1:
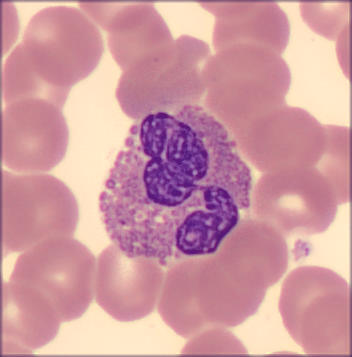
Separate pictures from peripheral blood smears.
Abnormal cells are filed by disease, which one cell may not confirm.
Eosinophil.
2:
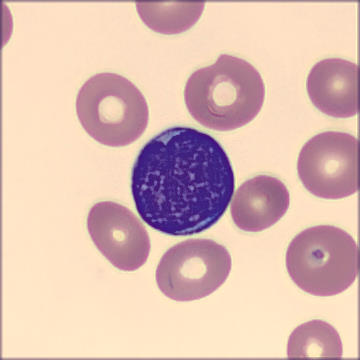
Lymphoblast.
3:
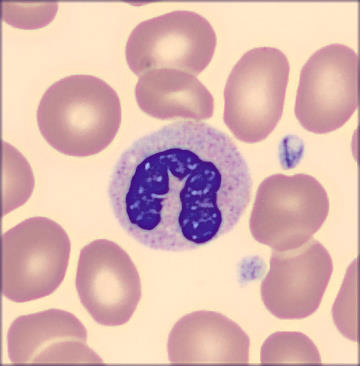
Neutrophil.
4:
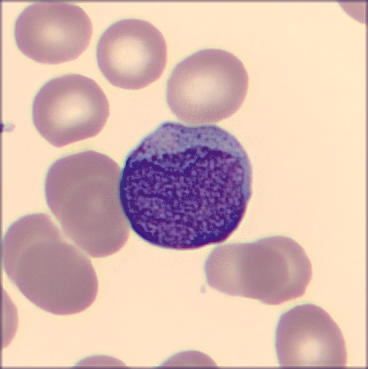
Myeloblast.
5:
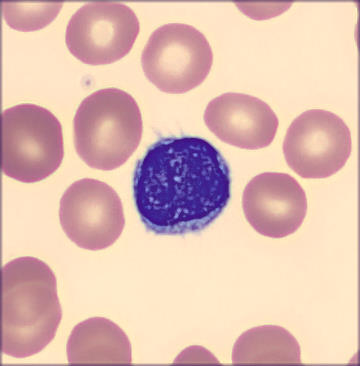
Lymphocyte.
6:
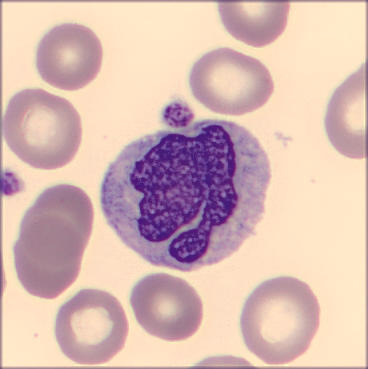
Monocyte.